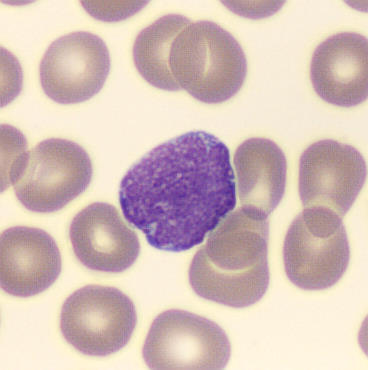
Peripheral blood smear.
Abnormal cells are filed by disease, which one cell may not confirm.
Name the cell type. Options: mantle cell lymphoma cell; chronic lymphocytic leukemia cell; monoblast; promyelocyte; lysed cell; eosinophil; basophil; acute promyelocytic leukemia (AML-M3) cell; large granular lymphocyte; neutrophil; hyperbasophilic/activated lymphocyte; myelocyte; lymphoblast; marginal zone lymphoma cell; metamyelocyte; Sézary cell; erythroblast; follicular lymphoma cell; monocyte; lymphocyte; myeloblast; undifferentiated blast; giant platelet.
Undifferentiated blast.